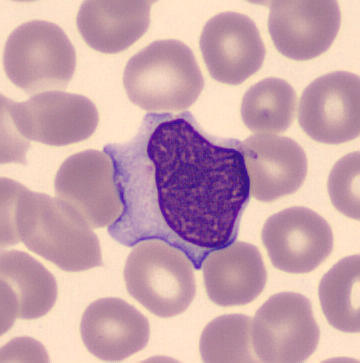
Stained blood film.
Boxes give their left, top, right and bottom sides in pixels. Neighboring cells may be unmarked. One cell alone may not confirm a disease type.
Hyperbasophilic/activated lymphocyte: left=105, top=110, right=251, bottom=269